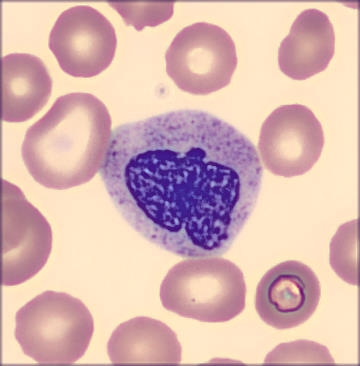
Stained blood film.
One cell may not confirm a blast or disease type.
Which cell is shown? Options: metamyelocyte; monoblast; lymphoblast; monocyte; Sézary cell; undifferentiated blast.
Metamyelocyte.